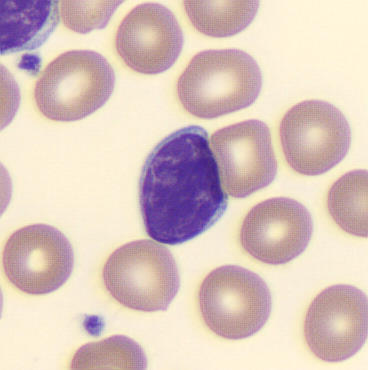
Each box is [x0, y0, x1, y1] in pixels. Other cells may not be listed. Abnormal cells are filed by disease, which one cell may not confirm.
Blood smear, cell morphology.
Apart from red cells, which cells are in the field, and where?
Chronic lymphocytic leukemia cell: [0, 1, 63, 56]
Chronic lymphocytic leukemia cell: [134, 123, 227, 244]